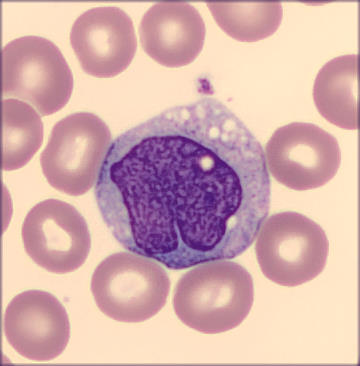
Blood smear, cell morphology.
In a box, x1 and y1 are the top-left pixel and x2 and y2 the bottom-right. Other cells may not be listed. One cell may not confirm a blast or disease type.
Monocyte: x1=92 y1=99 x2=272 y2=272